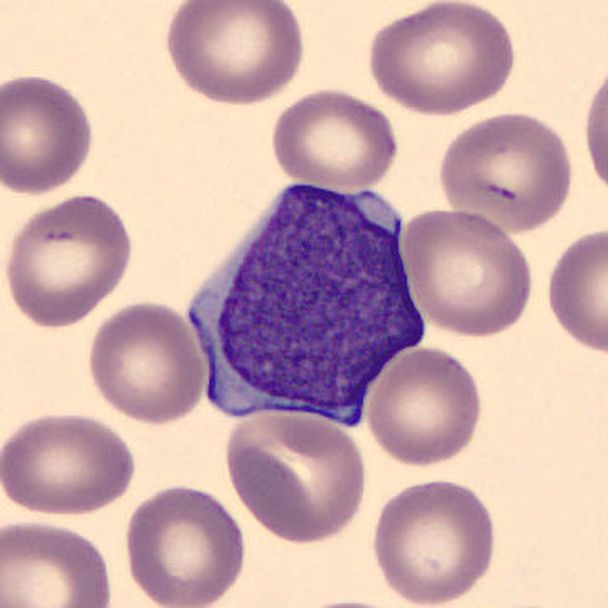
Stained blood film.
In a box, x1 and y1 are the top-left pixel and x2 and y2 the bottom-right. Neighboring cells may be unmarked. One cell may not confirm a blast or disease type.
Myeloblast: x1=187 y1=180 x2=427 y2=430